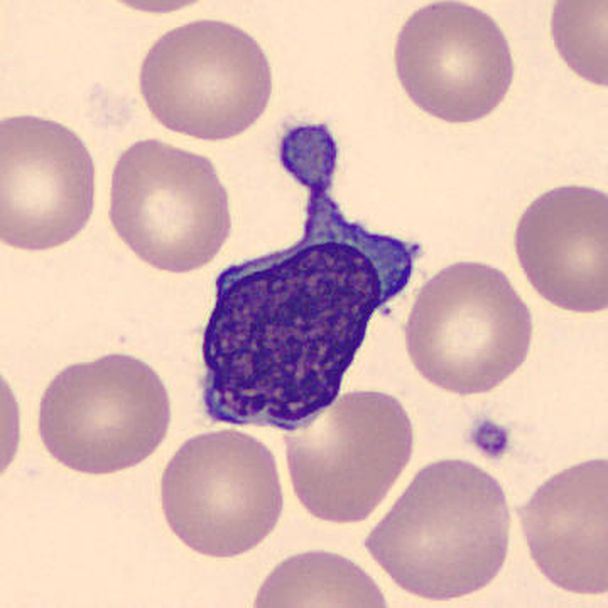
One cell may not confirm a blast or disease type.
Stained blood film.
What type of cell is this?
The cell is a marginal zone lymphoma cell.